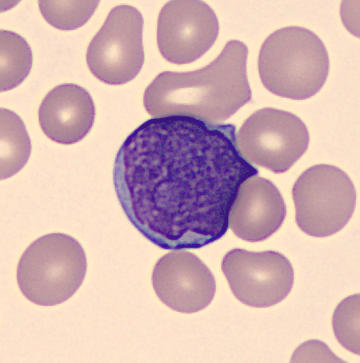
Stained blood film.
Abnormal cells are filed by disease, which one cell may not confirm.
Lymphoblast.